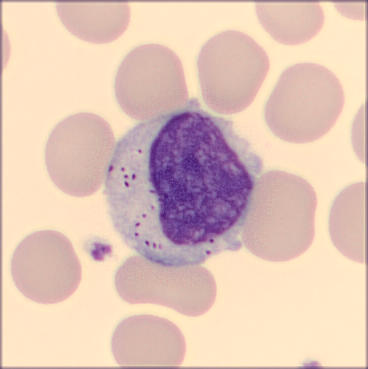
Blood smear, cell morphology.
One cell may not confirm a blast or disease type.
Large granular lymphocyte.